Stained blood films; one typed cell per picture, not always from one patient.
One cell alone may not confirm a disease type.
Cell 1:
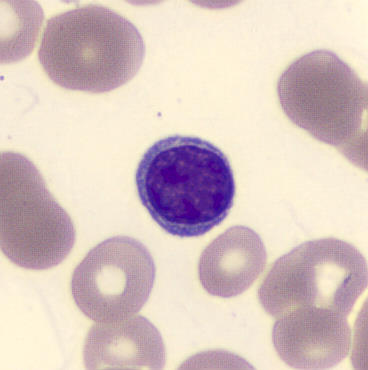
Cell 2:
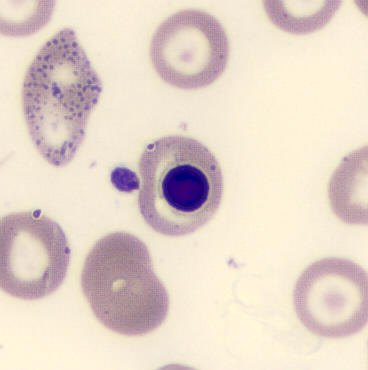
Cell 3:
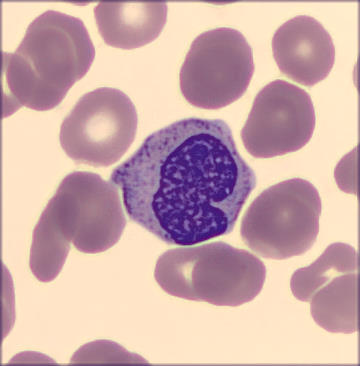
Cell 1: lymphocyte
Cell 2: erythroblast
Cell 3: metamyelocyte